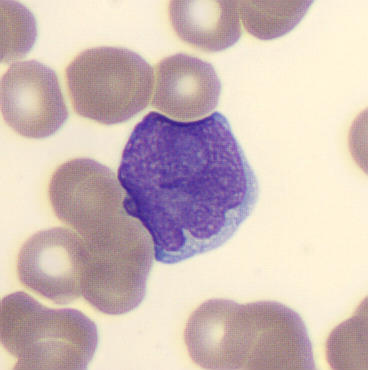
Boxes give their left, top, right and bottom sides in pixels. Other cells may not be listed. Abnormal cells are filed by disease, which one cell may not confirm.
Peripheral blood smear.
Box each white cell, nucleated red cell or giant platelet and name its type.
Undifferentiated blast: left=115, top=104, right=262, bottom=267